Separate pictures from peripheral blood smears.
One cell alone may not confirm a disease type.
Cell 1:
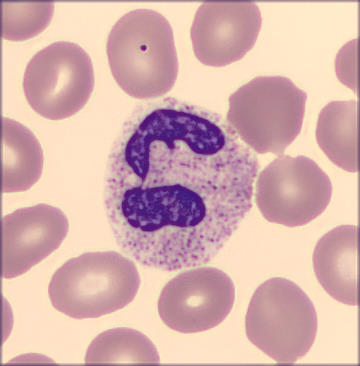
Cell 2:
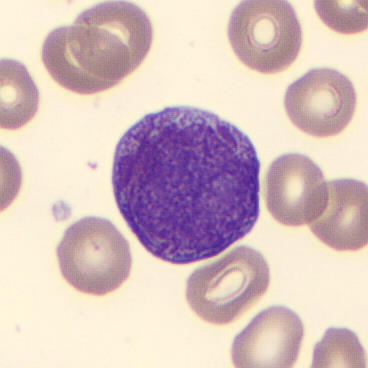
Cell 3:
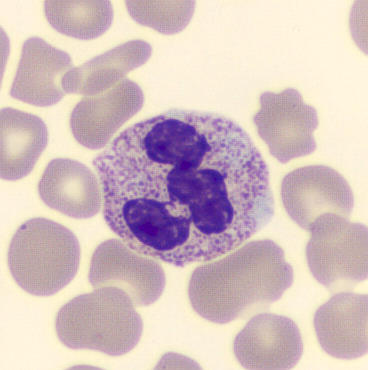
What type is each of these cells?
Cell 1: neutrophil
Cell 2: acute promyelocytic leukemia (AML-M3) cell
Cell 3: neutrophil